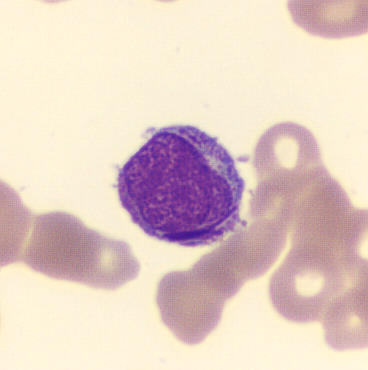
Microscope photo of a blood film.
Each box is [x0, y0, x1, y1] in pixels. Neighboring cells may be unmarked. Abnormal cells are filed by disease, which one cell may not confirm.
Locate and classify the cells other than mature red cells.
Acute promyelocytic leukemia (AML-M3) cell: [114, 120, 247, 250]